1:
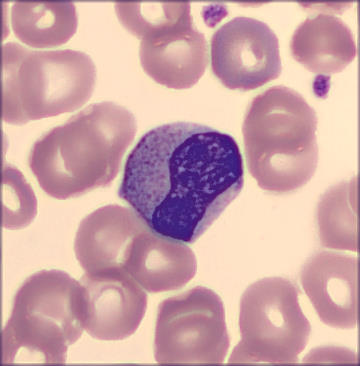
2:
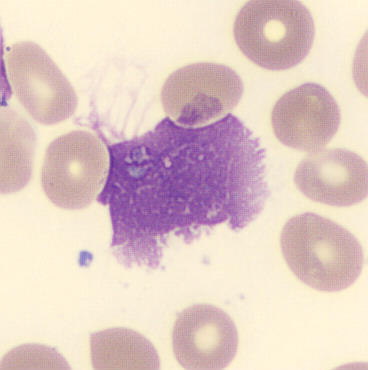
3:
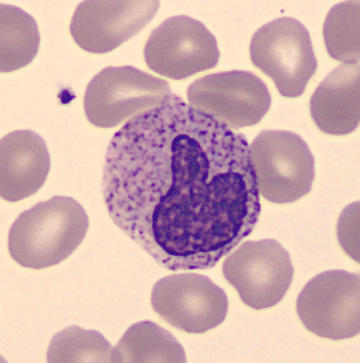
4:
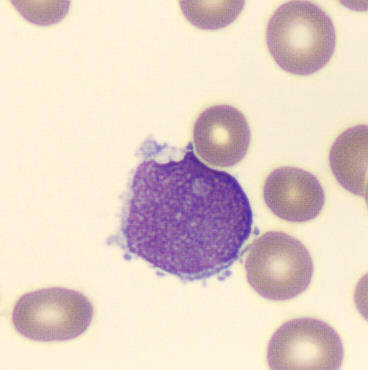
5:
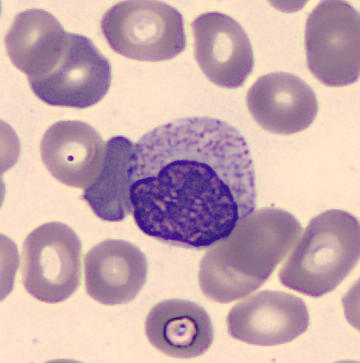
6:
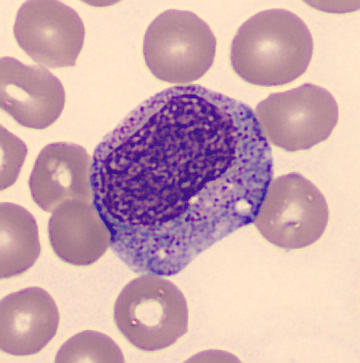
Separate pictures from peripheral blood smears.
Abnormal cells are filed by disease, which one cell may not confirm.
1: metamyelocyte
2: lysed cell
3: metamyelocyte
4: undifferentiated blast
5: myelocyte
6: promyelocyte